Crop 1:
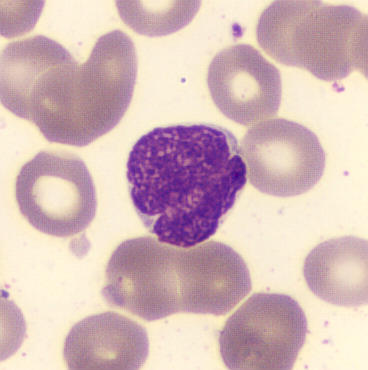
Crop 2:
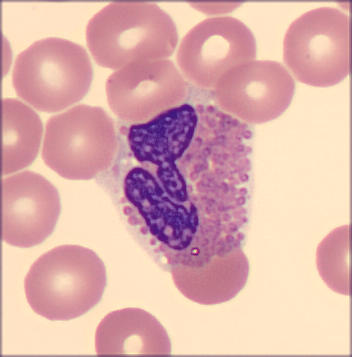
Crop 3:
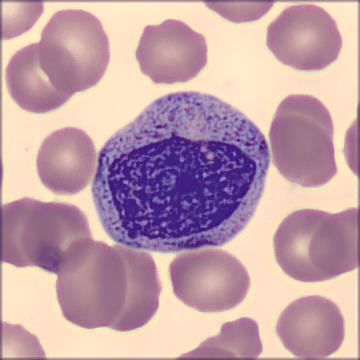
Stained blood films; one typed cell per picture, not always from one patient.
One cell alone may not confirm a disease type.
Crop 1: myeloblast
Crop 2: eosinophil
Crop 3: acute promyelocytic leukemia (AML-M3) cell